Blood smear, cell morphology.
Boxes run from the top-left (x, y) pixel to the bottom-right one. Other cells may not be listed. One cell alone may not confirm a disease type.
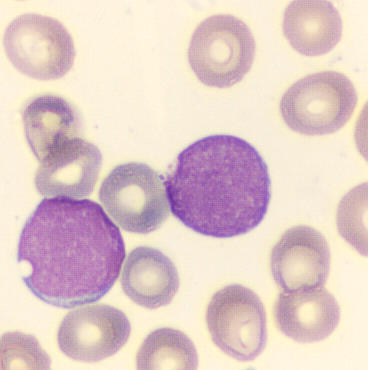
Lymphoblast: (16, 195) to (126, 309)
Lymphoblast: (162, 132) to (275, 242)